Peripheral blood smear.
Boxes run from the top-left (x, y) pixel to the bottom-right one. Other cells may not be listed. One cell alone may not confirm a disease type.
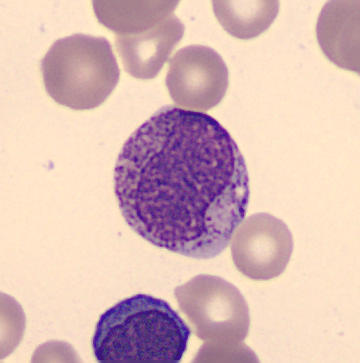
Lymphocyte: (77, 288) to (243, 363)
Myelocyte: (111, 106) to (251, 260)